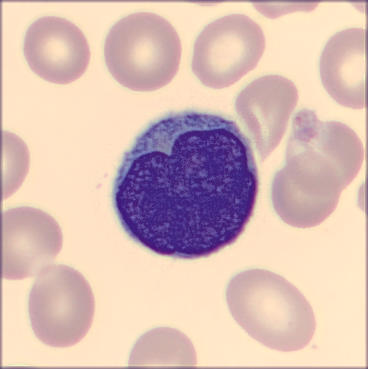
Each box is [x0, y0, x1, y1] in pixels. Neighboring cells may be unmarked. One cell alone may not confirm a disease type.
Stained blood film.
[110, 105, 260, 258]: Sézary cell